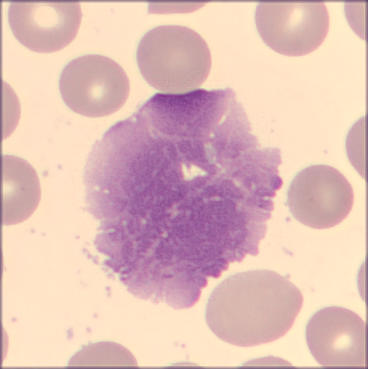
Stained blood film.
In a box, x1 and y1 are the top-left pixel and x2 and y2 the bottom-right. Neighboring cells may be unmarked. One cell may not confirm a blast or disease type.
Lysed cell: x1=86 y1=86 x2=277 y2=309